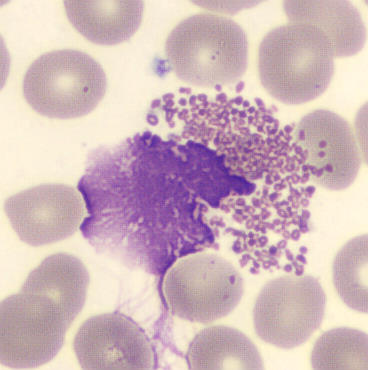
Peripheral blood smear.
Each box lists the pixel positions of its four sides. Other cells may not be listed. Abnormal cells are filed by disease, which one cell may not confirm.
left=81, top=86, right=316, bottom=279: eosinophil